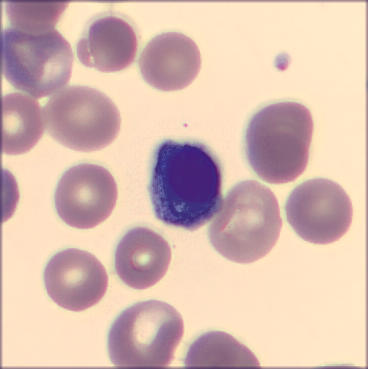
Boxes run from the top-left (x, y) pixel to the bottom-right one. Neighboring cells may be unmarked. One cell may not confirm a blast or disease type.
Peripheral blood smear.
Erythroblast: (145, 135) to (224, 230)